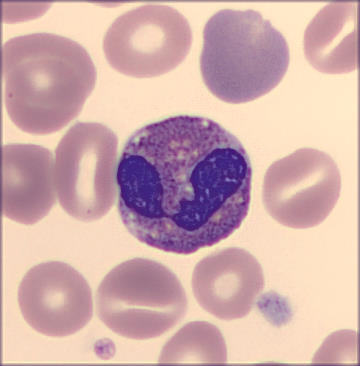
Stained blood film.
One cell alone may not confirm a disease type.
Classified as an eosinophil.